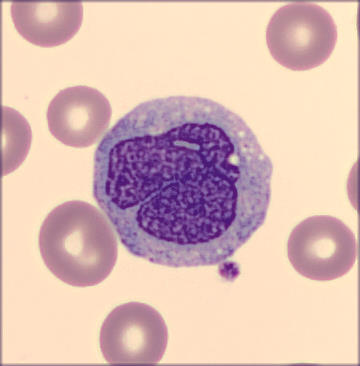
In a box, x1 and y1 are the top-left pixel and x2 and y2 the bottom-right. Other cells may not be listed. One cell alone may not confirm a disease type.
Stained blood film.
x1=91 y1=93 x2=273 y2=270: monocyte